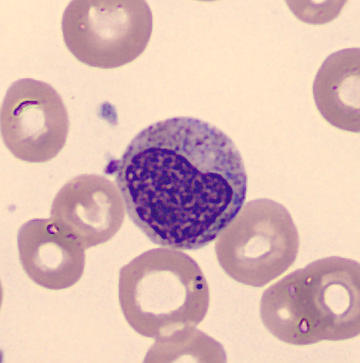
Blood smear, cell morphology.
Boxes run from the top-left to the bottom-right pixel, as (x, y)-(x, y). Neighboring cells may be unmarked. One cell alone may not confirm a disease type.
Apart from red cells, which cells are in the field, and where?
Myelocyte: (118, 114)-(250, 253)